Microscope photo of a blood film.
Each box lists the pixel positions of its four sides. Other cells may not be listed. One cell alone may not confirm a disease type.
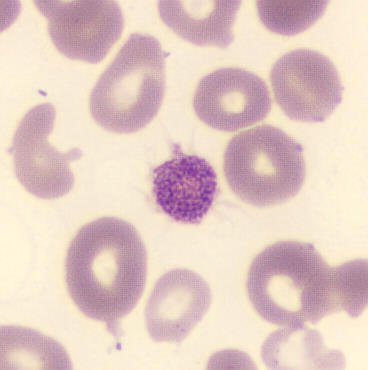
Giant platelet: left=146, top=145, right=223, bottom=215